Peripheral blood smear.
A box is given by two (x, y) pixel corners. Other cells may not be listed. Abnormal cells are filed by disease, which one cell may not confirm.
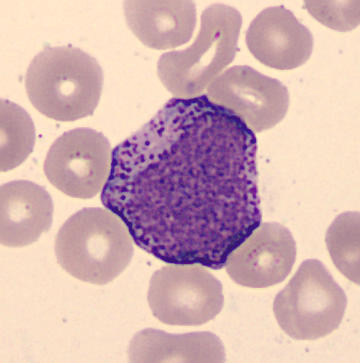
Promyelocyte: (99, 95)-(264, 271)